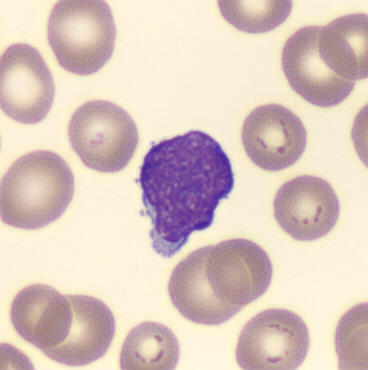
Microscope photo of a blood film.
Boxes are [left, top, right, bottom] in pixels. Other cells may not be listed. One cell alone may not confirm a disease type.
Lymphoblast: [135, 126, 236, 260]